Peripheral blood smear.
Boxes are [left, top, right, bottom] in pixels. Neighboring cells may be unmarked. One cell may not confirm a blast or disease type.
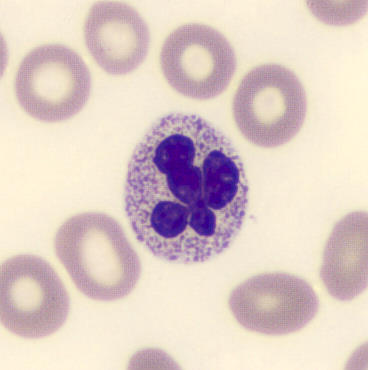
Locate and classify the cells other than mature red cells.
Neutrophil: [122, 109, 254, 267]